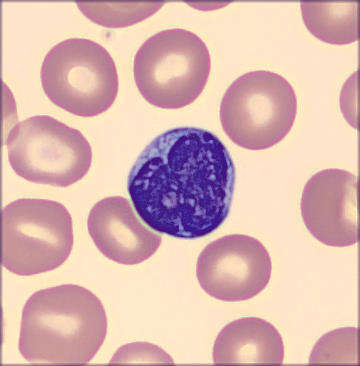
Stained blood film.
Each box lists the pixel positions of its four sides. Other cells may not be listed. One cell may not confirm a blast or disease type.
left=126, top=123, right=236, bottom=239: follicular lymphoma cell